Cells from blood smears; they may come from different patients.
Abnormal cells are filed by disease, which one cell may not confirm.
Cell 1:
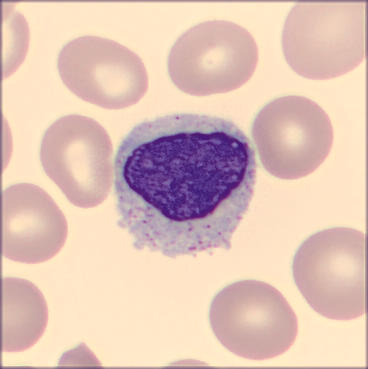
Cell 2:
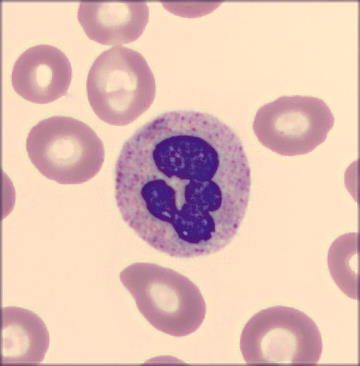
Cell 1: large granular lymphocyte
Cell 2: neutrophil